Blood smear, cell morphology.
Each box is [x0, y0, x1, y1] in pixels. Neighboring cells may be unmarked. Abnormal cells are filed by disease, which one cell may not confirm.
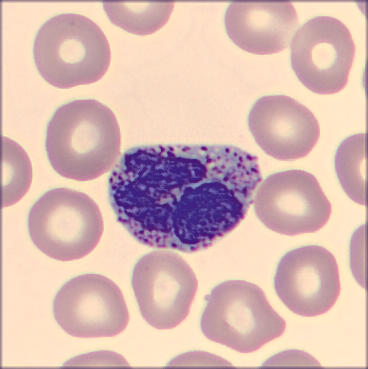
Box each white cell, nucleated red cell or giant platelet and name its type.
Basophil: [104, 138, 261, 254]